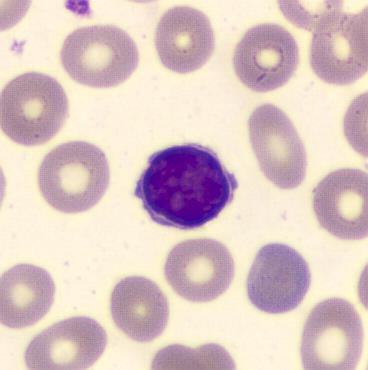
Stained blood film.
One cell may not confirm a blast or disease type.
Cell type: lymphocyte.